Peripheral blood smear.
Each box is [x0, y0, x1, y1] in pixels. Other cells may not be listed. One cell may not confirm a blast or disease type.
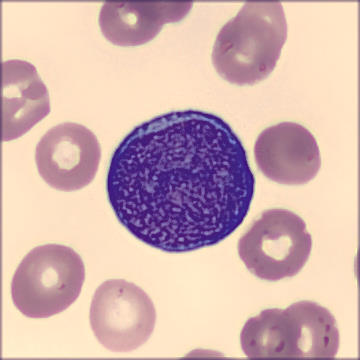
Undifferentiated blast: [104, 105, 255, 252]